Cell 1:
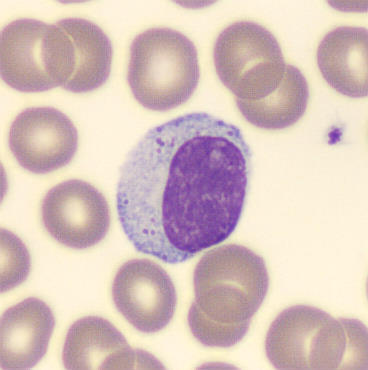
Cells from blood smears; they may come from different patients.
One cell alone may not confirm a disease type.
Large granular lymphocyte.
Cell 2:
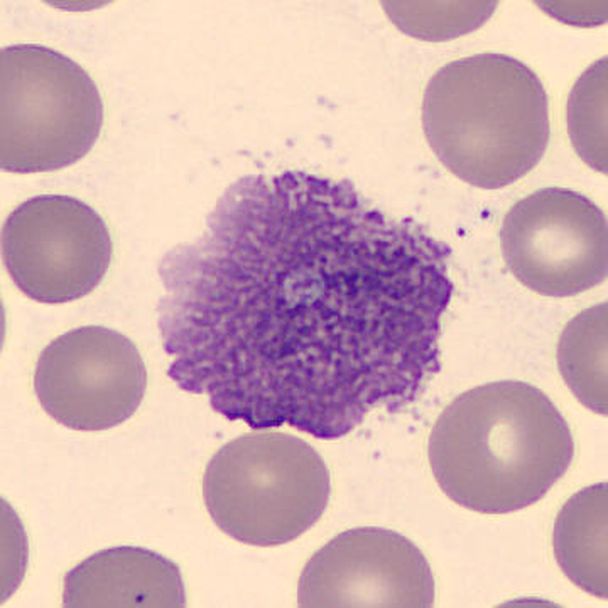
Lysed cell.
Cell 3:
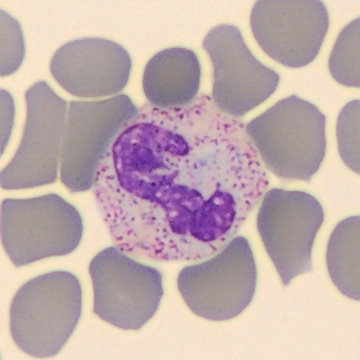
Neutrophil.